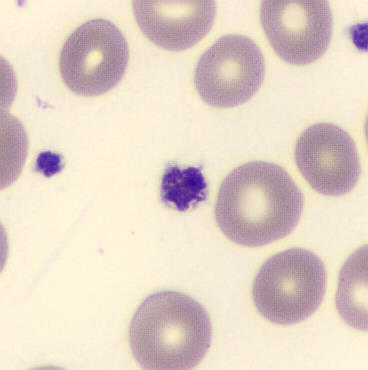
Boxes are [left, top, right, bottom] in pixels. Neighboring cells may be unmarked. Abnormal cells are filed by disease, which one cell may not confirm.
Microscope photo of a blood film.
Giant platelet: [136, 154, 211, 217]